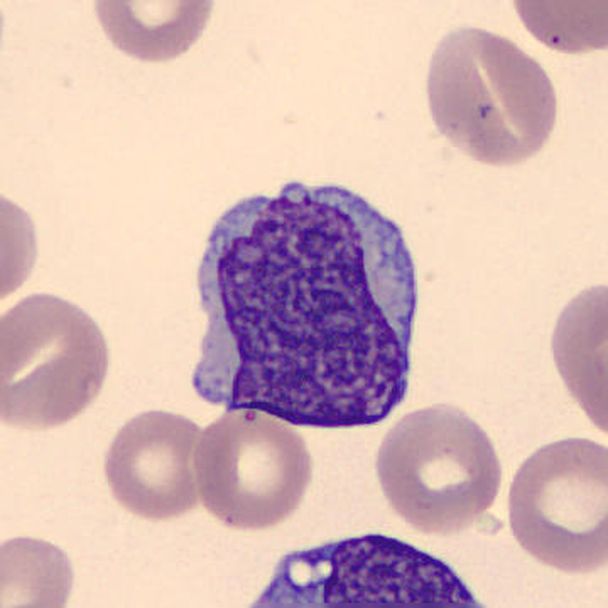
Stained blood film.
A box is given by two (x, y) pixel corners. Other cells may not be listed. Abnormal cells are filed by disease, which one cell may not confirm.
Monoblast: (192, 175)-(424, 427)